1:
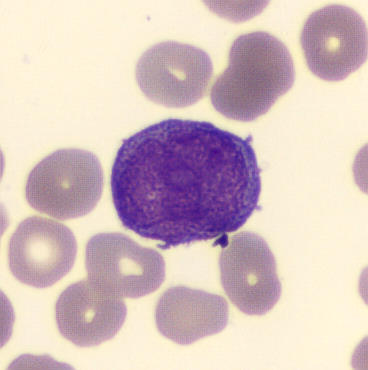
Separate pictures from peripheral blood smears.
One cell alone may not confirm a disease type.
Acute promyelocytic leukemia (AML-M3) cell.
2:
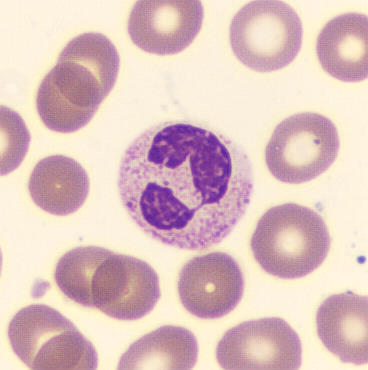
Neutrophil.